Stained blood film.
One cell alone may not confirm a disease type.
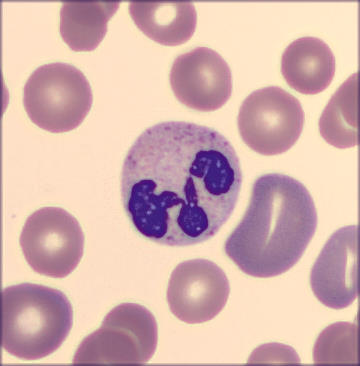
Cell type: neutrophil.